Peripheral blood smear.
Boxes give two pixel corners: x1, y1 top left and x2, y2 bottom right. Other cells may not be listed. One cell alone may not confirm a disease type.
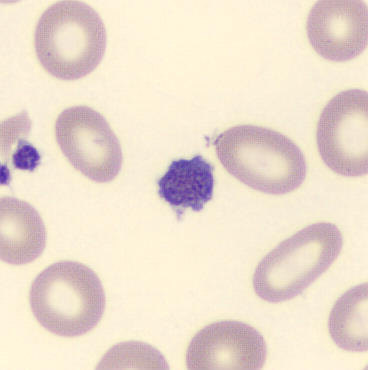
Giant platelet: x1=154 y1=155 x2=215 y2=219